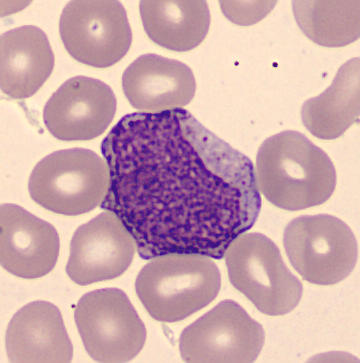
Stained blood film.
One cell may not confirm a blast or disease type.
This is a myelocyte.